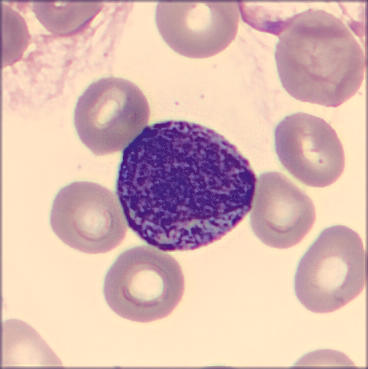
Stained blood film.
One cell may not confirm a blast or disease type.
The cell is a myelocyte.